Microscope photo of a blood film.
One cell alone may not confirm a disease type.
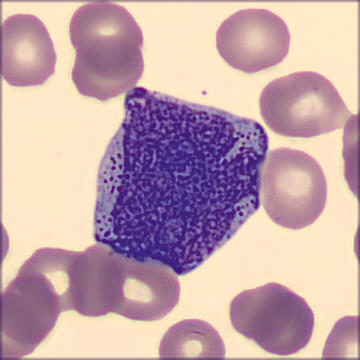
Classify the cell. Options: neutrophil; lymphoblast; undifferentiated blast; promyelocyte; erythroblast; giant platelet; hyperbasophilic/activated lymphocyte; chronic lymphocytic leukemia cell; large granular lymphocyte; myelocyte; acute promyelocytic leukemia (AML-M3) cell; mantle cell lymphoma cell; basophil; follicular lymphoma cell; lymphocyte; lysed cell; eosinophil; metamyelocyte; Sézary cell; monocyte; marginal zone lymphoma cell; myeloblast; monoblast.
This is an acute promyelocytic leukemia (AML-M3) cell.